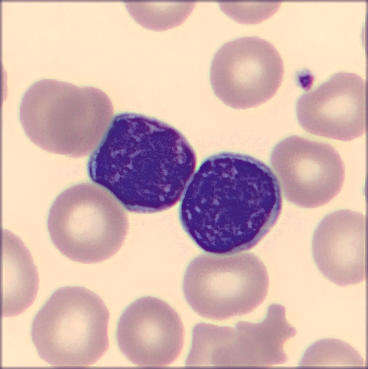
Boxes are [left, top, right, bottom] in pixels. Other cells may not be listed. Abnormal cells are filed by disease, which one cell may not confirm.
Microscope photo of a blood film.
Chronic lymphocytic leukemia cell: [87, 109, 194, 213]
Chronic lymphocytic leukemia cell: [180, 150, 280, 254]